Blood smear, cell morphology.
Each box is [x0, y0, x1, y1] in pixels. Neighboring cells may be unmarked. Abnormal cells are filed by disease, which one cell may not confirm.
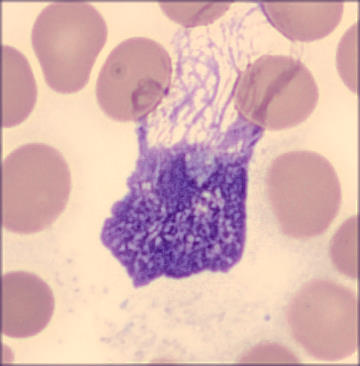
Lysed cell: [98, 124, 253, 281]